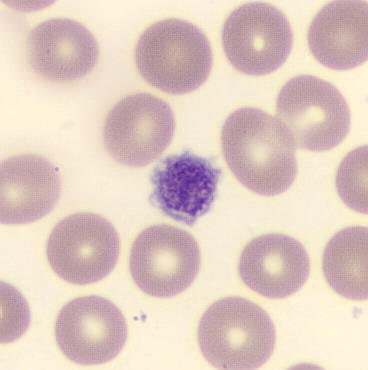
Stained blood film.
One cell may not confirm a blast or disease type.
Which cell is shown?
Giant platelet.